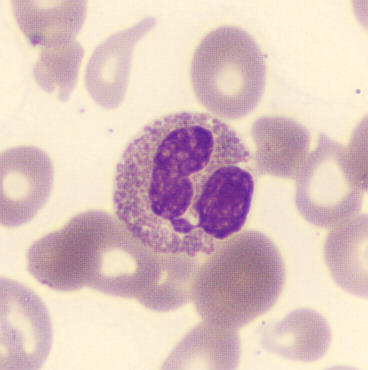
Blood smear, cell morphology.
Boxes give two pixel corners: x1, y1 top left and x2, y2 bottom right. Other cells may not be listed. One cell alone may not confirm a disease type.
Eosinophil: x1=110 y1=107 x2=254 y2=257